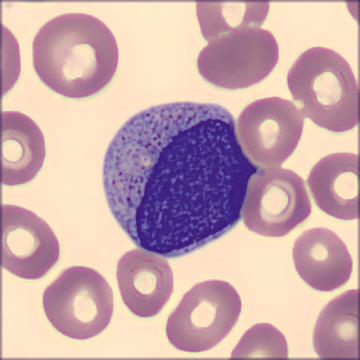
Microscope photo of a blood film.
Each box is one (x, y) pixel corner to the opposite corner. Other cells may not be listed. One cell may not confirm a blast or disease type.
Acute promyelocytic leukemia (AML-M3) cell: (100, 98) to (255, 259)